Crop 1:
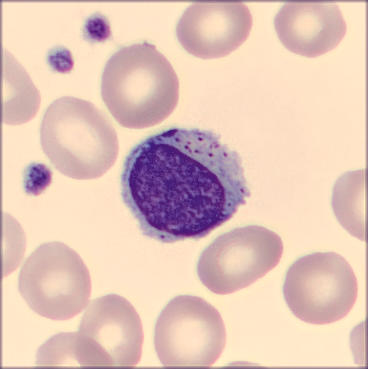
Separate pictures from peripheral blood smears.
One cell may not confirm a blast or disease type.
Large granular lymphocyte.
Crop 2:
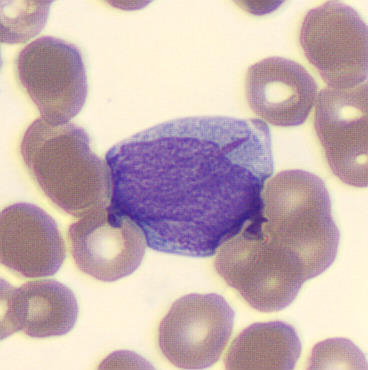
Myeloblast.
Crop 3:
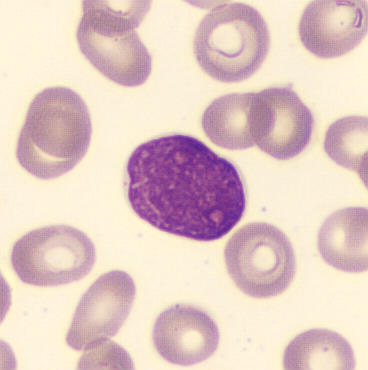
Lymphoblast.
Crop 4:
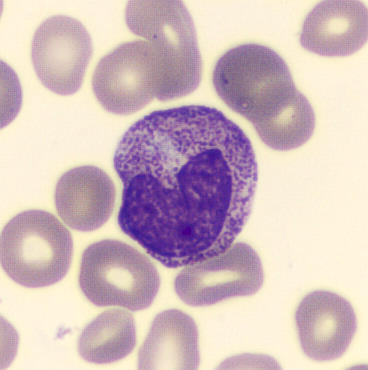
Metamyelocyte.